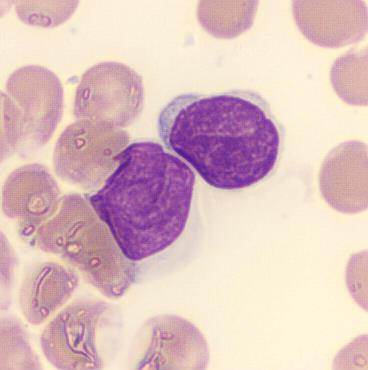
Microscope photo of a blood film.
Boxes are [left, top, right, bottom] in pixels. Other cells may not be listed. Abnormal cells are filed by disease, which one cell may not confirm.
Sézary cell: [72, 135, 195, 246]
Sézary cell: [159, 86, 285, 196]